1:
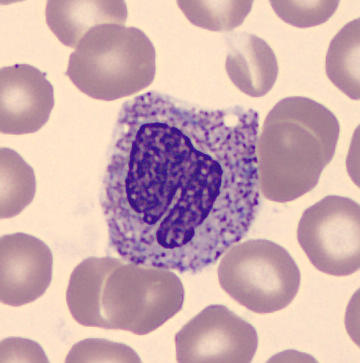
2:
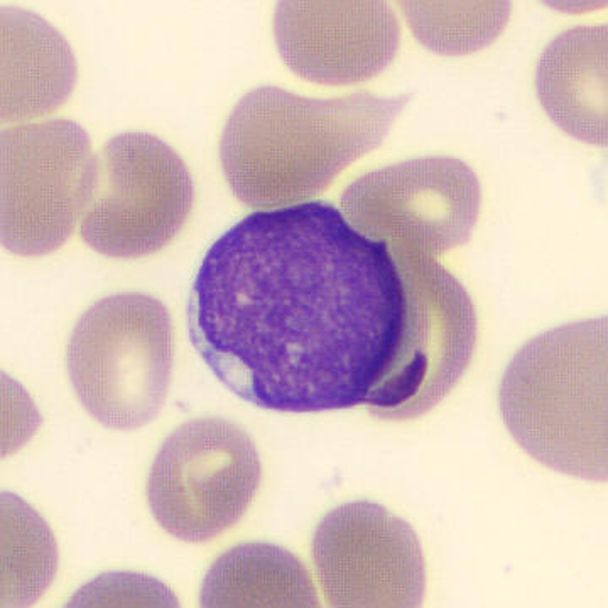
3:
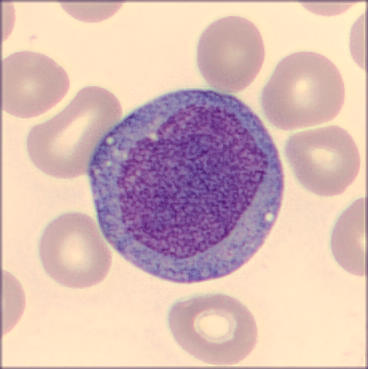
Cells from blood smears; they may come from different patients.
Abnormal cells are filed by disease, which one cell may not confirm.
1: neutrophil
2: undifferentiated blast
3: monoblast